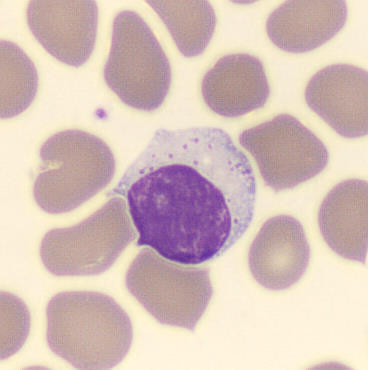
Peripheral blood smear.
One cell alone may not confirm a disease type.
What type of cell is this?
Large granular lymphocyte.